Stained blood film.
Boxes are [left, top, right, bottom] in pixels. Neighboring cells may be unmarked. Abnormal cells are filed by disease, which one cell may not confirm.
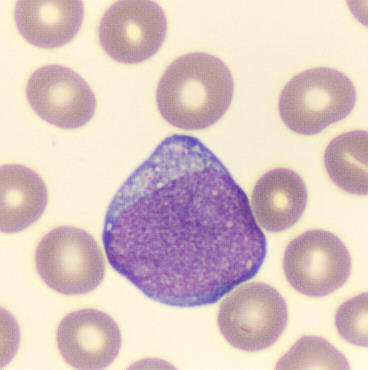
Undifferentiated blast: [97, 131, 268, 311]